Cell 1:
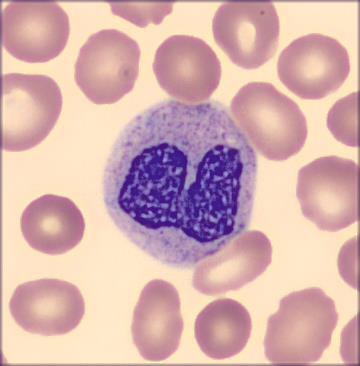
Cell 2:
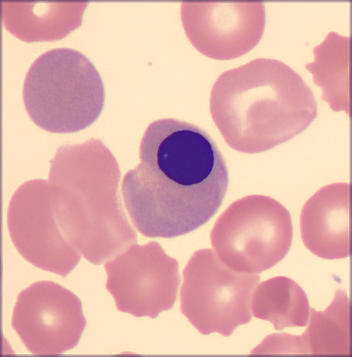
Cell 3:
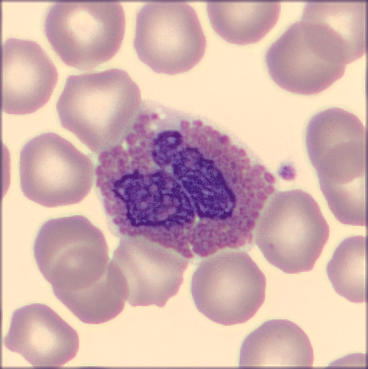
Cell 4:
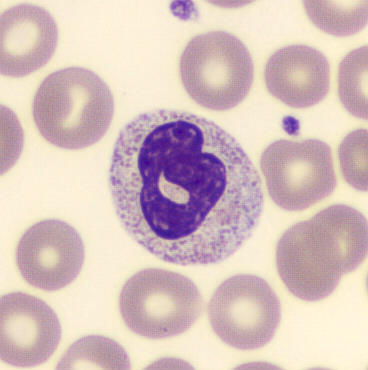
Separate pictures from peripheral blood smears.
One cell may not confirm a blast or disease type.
Cell 1: metamyelocyte
Cell 2: erythroblast
Cell 3: eosinophil
Cell 4: neutrophil